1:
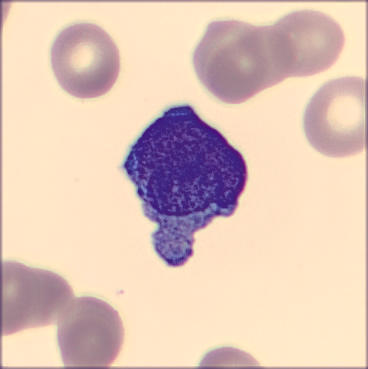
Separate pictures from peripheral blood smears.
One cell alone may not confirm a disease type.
Acute promyelocytic leukemia (AML-M3) cell.
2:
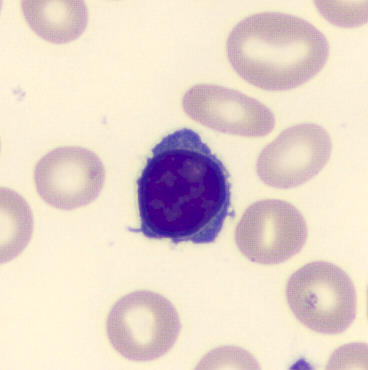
Lymphocyte.
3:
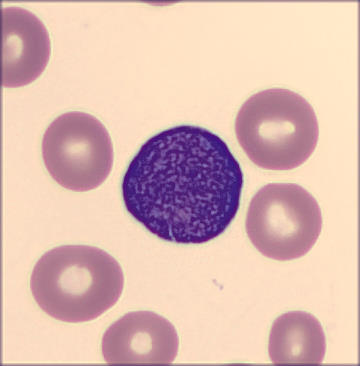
Lymphoblast.
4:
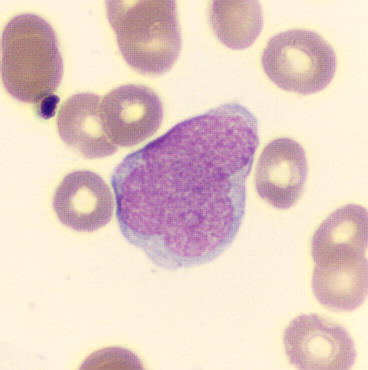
Acute promyelocytic leukemia (AML-M3) cell.